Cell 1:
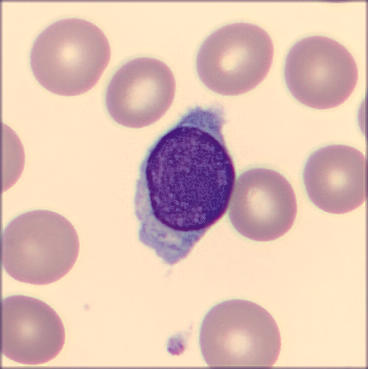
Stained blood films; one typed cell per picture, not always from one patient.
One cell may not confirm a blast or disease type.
Lymphocyte.
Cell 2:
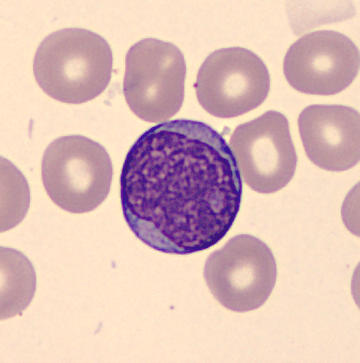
Lymphoblast.
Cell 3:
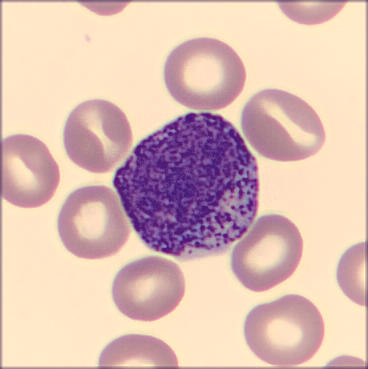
Myelocyte.
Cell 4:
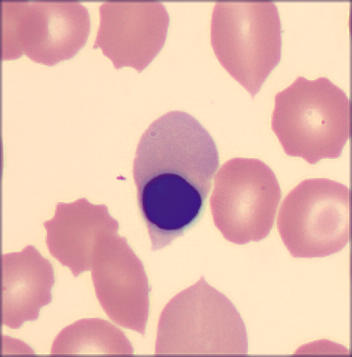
Erythroblast.